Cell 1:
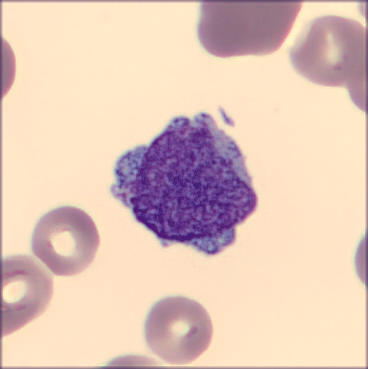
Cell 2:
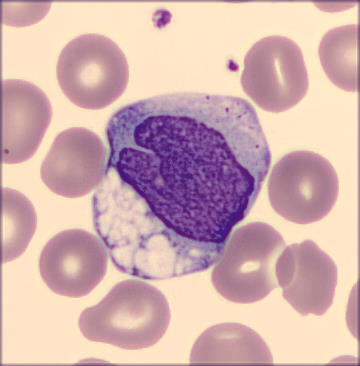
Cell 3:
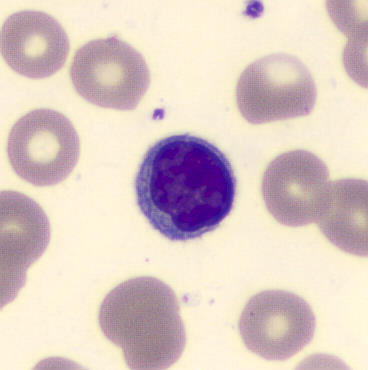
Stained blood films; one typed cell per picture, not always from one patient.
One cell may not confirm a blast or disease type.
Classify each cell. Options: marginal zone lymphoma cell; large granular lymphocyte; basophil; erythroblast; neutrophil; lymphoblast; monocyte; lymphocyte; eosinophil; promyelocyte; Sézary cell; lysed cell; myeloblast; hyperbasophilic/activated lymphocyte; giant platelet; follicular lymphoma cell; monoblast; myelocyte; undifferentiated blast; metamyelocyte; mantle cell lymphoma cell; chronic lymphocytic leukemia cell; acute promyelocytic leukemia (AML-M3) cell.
Cell 1: myeloblast
Cell 2: monocyte
Cell 3: lymphocyte